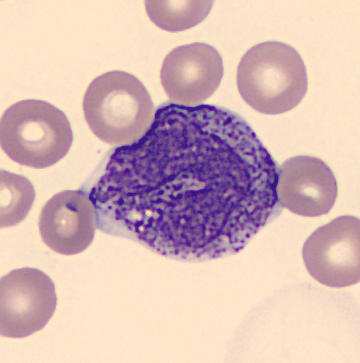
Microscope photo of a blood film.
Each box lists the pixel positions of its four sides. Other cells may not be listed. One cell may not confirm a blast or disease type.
left=86, top=99, right=282, bottom=265: promyelocyte